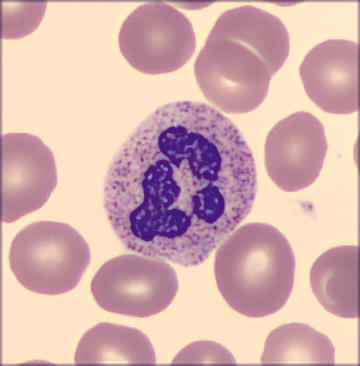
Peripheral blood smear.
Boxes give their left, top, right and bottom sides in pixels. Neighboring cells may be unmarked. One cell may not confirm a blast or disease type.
Neutrophil: left=101, top=99, right=258, bottom=267